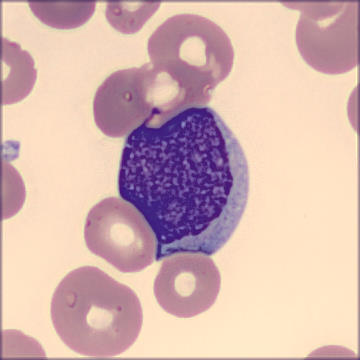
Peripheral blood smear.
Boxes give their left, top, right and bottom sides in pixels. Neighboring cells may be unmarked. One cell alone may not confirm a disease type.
left=116, top=104, right=252, bottom=257: undifferentiated blast